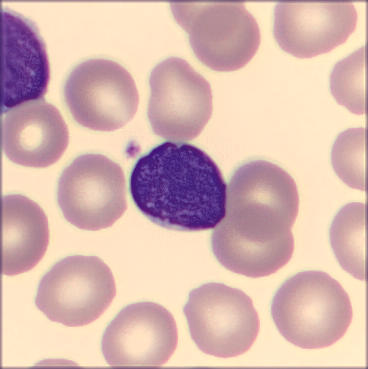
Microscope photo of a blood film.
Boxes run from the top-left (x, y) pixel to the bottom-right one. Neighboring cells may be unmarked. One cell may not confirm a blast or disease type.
(128, 137) to (228, 233): follicular lymphoma cell